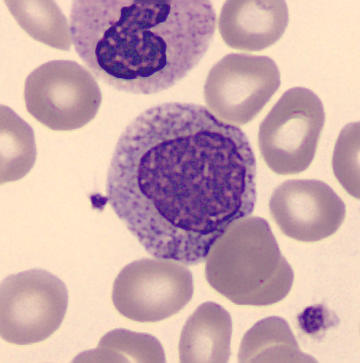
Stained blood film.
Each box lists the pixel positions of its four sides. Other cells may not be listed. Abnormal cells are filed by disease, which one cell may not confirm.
Myelocyte: left=106, top=101, right=258, bottom=264